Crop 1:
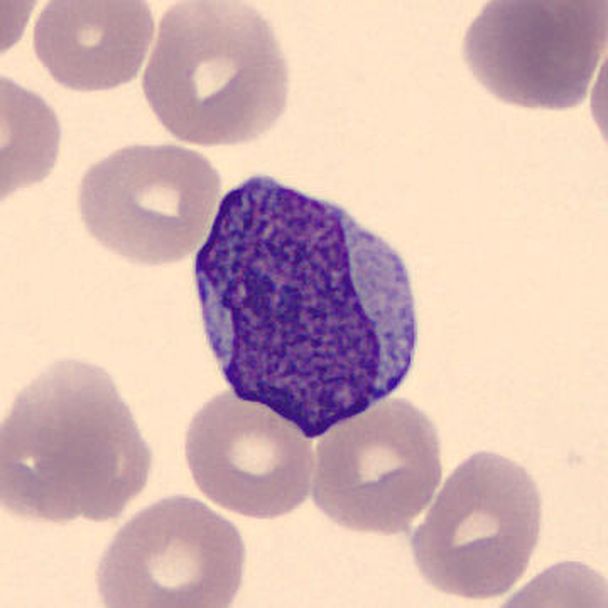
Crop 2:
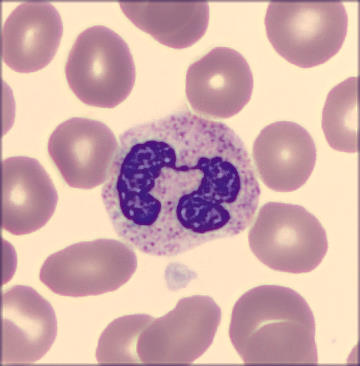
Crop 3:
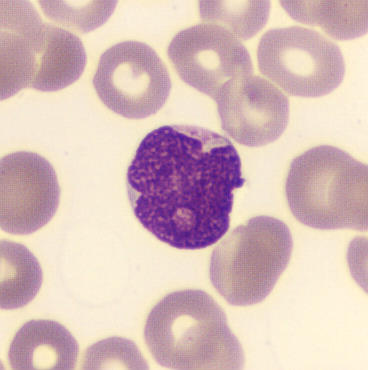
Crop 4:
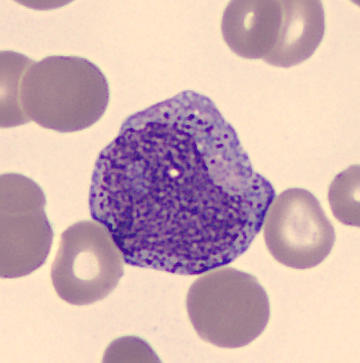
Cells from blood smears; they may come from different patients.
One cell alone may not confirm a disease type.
Crop 1: myeloblast
Crop 2: neutrophil
Crop 3: myeloblast
Crop 4: promyelocyte